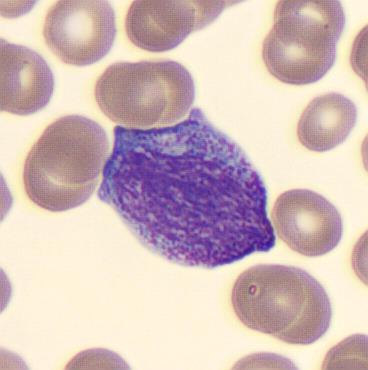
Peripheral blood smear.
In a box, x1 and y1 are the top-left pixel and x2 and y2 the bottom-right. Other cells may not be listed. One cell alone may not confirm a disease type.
Promyelocyte: x1=96 y1=104 x2=279 y2=272